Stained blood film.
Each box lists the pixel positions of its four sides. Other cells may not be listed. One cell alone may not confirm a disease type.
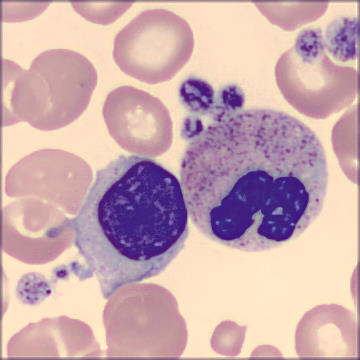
Large granular lymphocyte: left=74, top=153, right=190, bottom=298